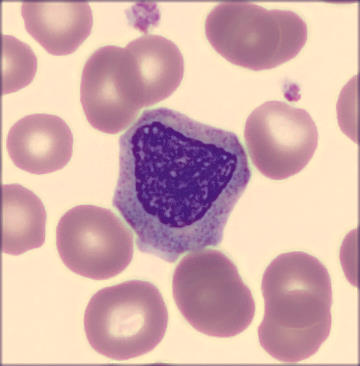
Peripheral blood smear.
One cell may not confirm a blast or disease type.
Myelocyte.